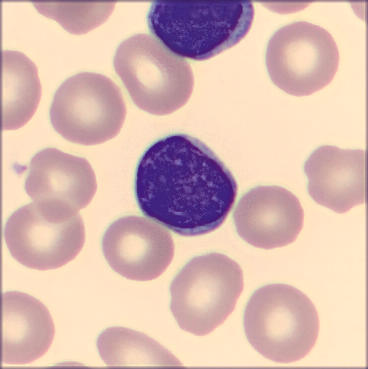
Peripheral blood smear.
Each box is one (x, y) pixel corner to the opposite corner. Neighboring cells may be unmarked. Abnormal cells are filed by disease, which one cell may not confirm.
(132, 131) to (237, 236): chronic lymphocytic leukemia cell